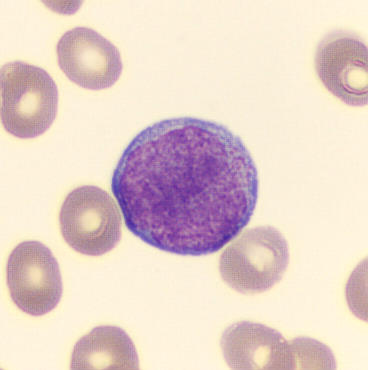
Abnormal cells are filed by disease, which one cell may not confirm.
Peripheral blood smear.
Classified as an acute promyelocytic leukemia (AML-M3) cell.